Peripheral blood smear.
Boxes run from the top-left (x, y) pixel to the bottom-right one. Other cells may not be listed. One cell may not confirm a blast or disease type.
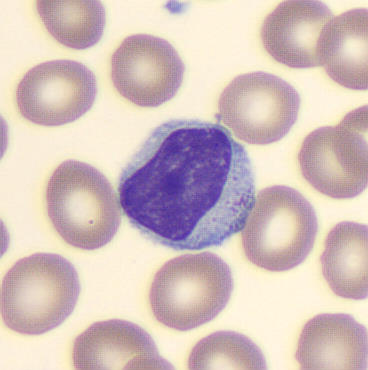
(114, 116) to (259, 253): large granular lymphocyte